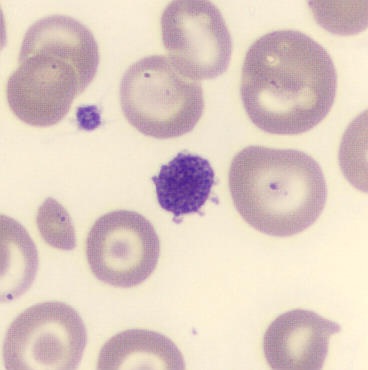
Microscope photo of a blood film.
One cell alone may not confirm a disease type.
Giant platelet.